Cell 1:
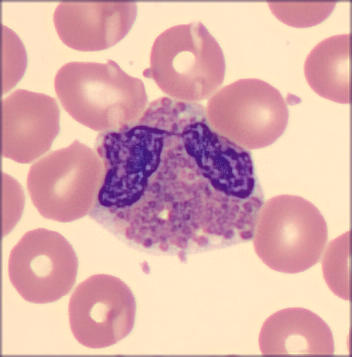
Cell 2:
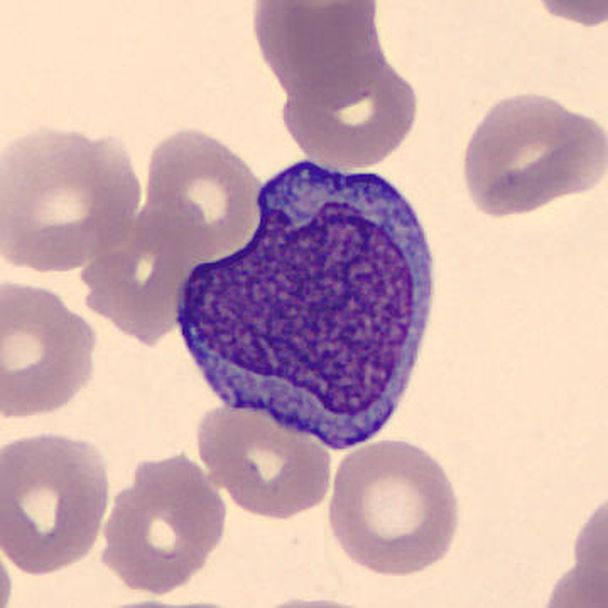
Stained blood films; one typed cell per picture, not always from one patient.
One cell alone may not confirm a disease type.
Cell 1: eosinophil
Cell 2: myeloblast